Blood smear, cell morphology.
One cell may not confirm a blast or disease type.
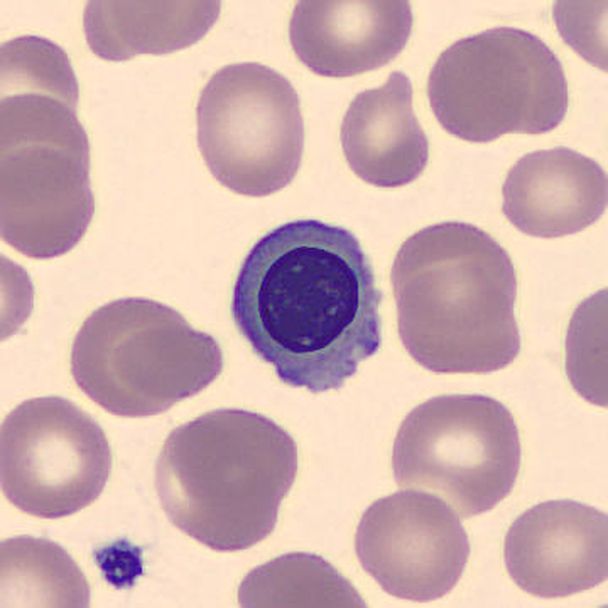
This is an erythroblast.